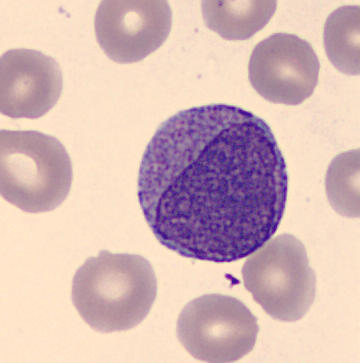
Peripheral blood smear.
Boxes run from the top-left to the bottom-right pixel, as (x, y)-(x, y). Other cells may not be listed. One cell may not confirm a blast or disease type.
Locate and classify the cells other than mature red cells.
Acute promyelocytic leukemia (AML-M3) cell: (134, 102)-(290, 266)